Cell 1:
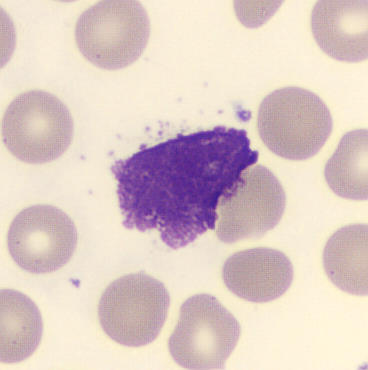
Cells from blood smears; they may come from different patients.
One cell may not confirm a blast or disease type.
Lysed cell.
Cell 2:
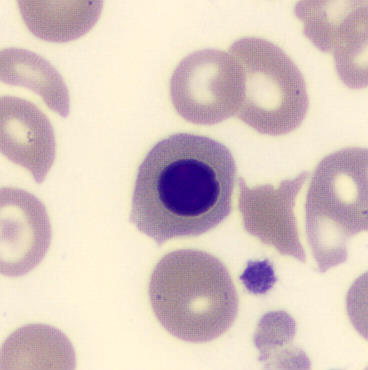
Erythroblast.
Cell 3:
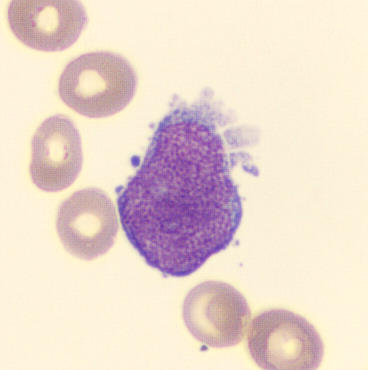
Acute promyelocytic leukemia (AML-M3) cell.
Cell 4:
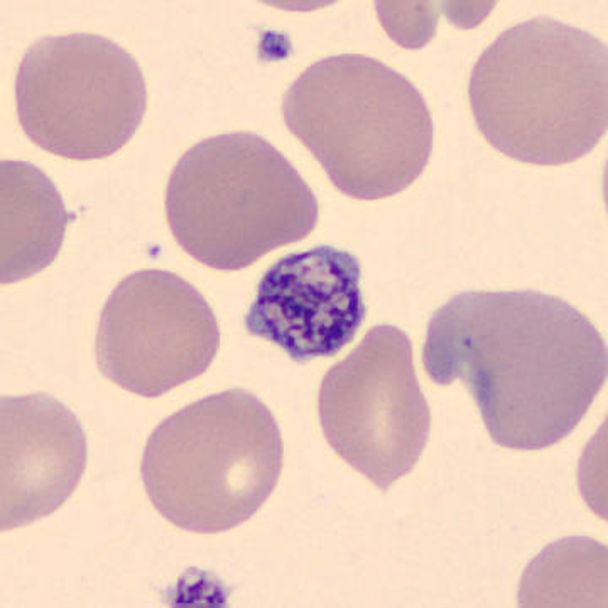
Giant platelet.
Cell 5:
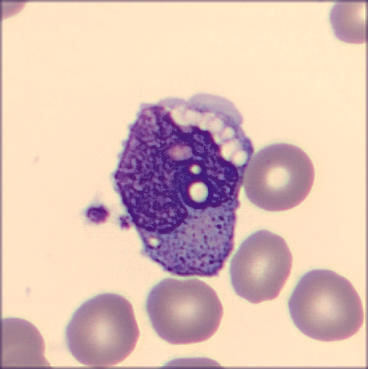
Monocyte.
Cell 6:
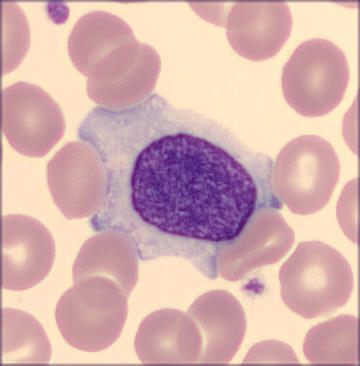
Hyperbasophilic/activated lymphocyte.